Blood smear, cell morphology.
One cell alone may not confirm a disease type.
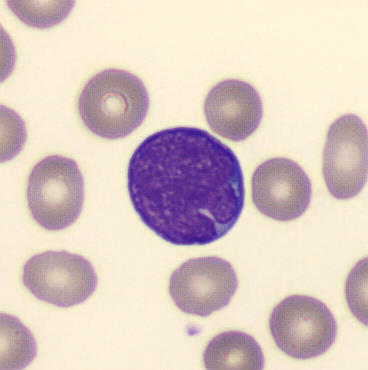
The cell is a lymphoblast.